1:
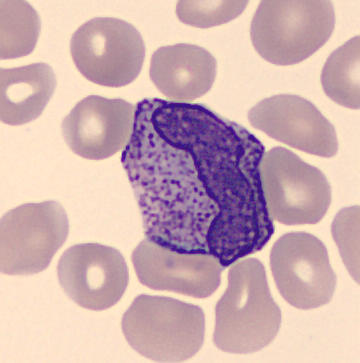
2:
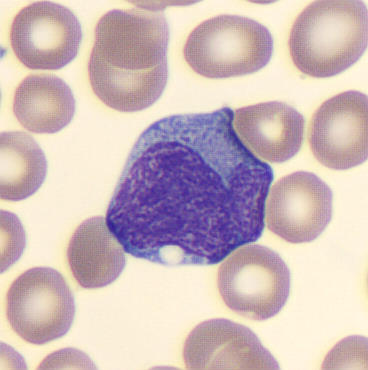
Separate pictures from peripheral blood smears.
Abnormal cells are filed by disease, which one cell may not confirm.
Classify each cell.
1: metamyelocyte
2: mantle cell lymphoma cell